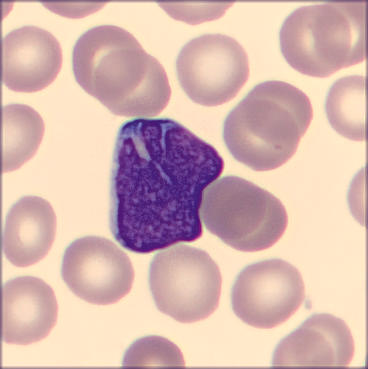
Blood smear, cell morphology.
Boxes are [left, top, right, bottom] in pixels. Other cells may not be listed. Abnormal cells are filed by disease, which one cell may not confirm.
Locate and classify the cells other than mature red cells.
Lymphoblast: [108, 116, 221, 255]